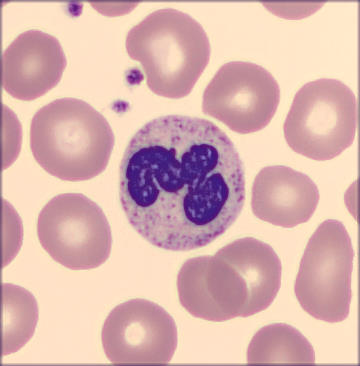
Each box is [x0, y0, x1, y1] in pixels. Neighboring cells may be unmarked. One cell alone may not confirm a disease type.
Stained blood film.
Neutrophil: [117, 113, 246, 252]